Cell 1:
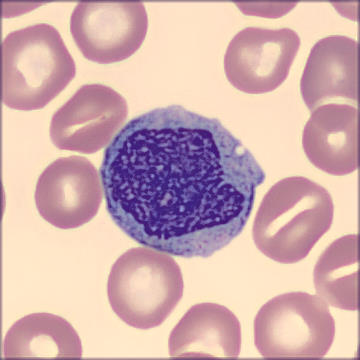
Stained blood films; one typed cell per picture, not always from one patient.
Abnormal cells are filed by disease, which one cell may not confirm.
Monocyte.
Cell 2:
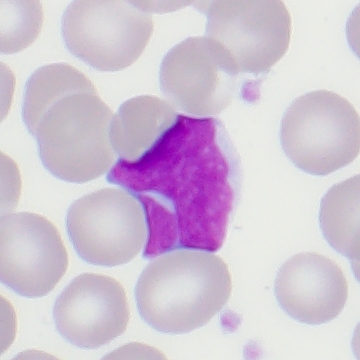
Follicular lymphoma cell.
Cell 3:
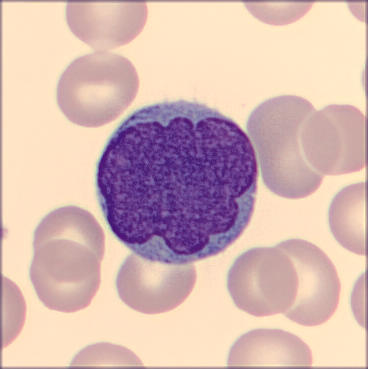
Sézary cell.
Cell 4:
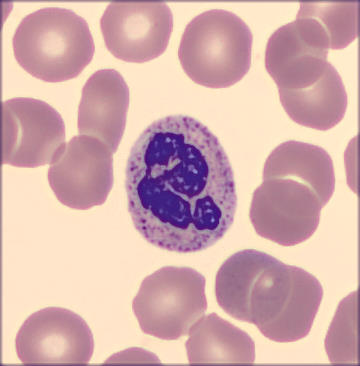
Neutrophil.
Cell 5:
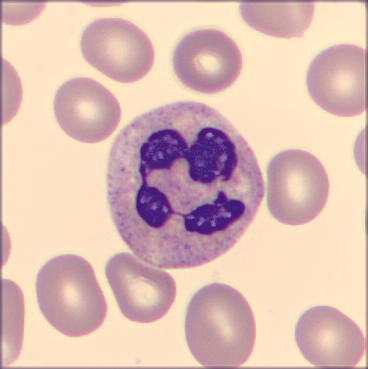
Neutrophil.
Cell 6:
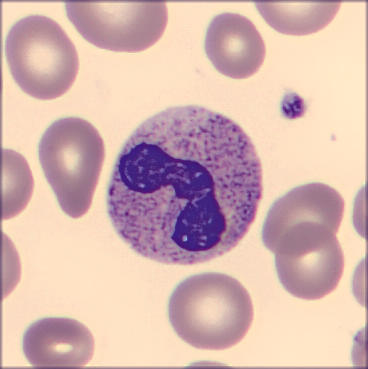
Neutrophil.